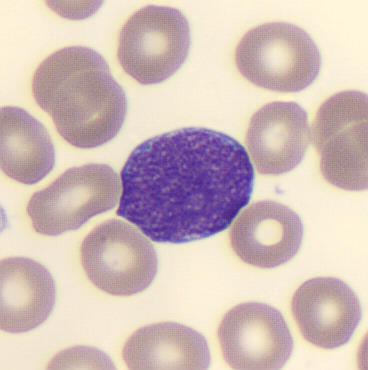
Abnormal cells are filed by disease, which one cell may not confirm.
Microscope photo of a blood film.
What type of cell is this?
Undifferentiated blast.